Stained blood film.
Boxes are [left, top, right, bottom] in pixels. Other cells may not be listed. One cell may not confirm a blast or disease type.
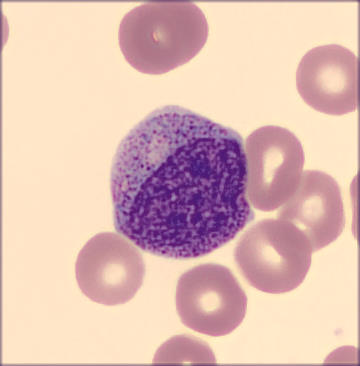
Myelocyte: [108, 104, 251, 259]